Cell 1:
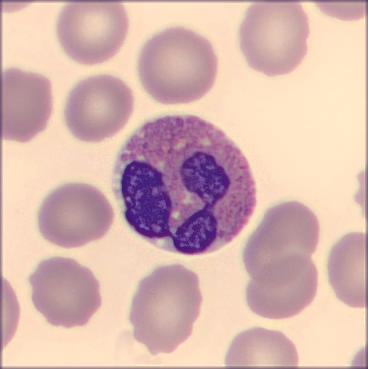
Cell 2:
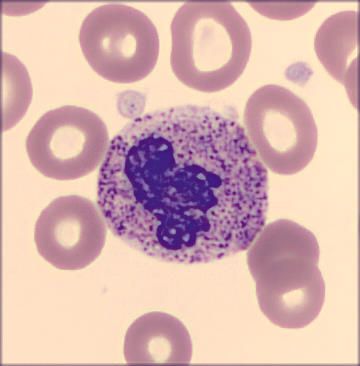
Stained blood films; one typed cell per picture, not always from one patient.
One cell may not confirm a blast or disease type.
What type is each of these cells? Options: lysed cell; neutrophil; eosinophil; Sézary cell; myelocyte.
Cell 1: eosinophil
Cell 2: neutrophil